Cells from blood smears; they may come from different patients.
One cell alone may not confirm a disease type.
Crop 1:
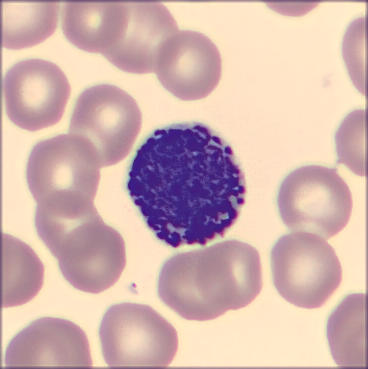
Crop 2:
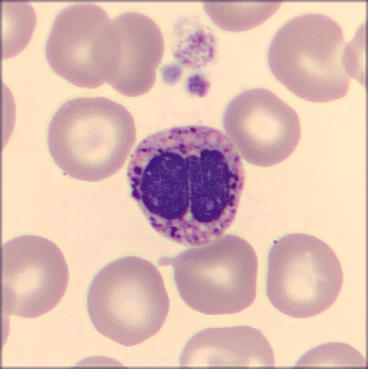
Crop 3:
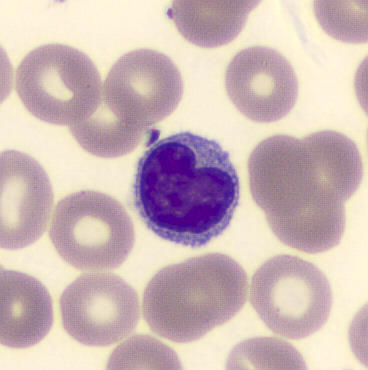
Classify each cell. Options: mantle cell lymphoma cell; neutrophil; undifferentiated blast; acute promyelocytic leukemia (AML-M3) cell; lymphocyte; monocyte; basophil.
Crop 1: basophil
Crop 2: basophil
Crop 3: lymphocyte